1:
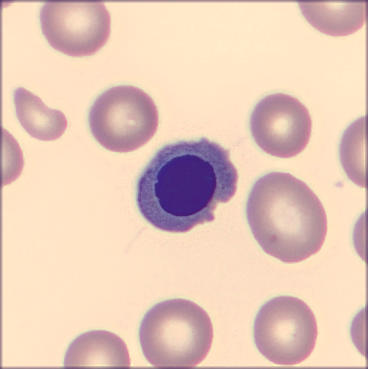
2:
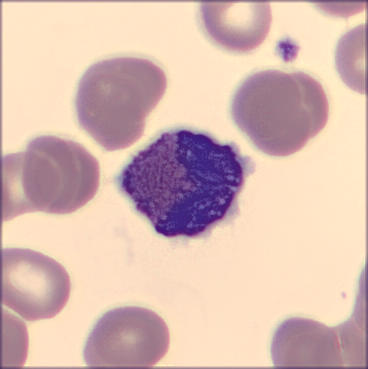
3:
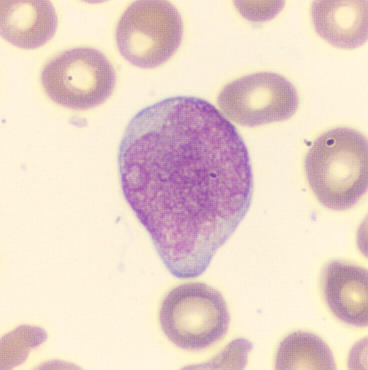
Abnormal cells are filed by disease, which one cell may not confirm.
Separate pictures from peripheral blood smears.
1: erythroblast
2: eosinophil
3: acute promyelocytic leukemia (AML-M3) cell